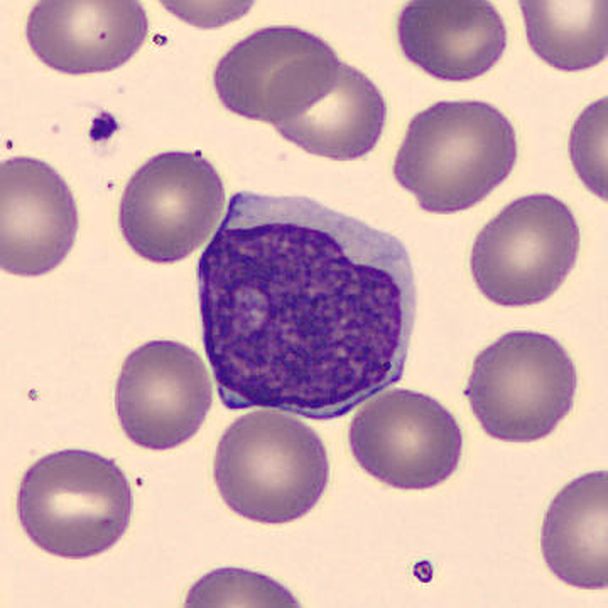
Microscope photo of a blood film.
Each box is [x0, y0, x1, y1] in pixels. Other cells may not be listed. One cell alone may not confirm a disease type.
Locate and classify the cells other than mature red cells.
Marginal zone lymphoma cell: [193, 192, 422, 426]